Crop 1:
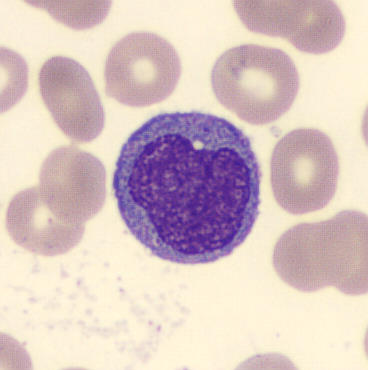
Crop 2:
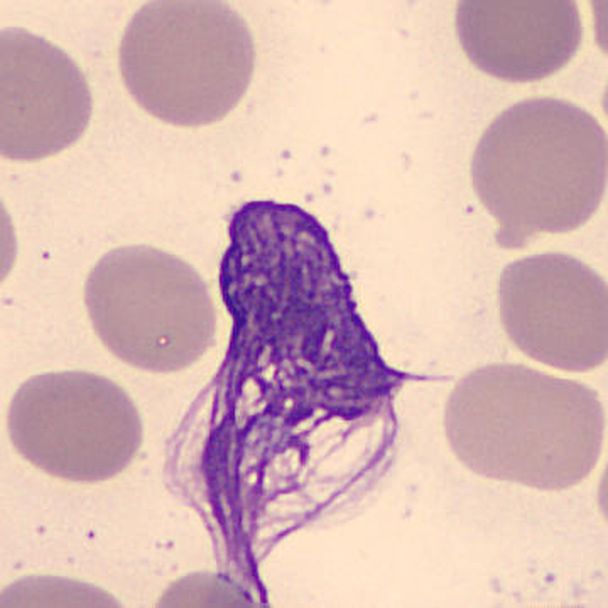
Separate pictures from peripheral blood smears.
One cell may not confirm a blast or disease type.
Crop 1: monocyte
Crop 2: lysed cell